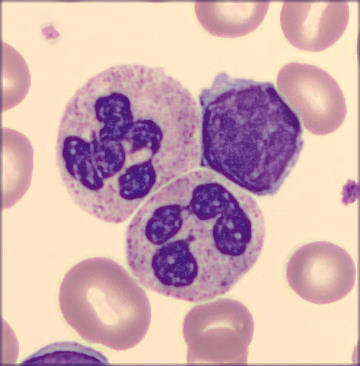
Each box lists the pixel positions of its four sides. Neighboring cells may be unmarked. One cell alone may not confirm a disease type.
Microscope photo of a blood film.
3 cells are marked: neutrophil (2) and chronic lymphocytic leukemia cell (1).
left=51, top=54, right=198, bottom=208: neutrophil
left=124, top=163, right=266, bottom=296: neutrophil
left=197, top=73, right=302, bottom=196: chronic lymphocytic leukemia cell